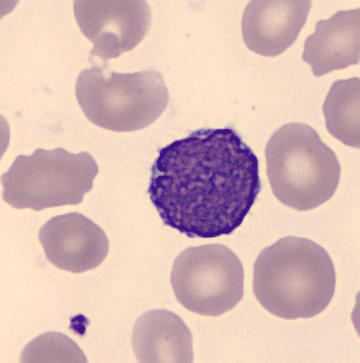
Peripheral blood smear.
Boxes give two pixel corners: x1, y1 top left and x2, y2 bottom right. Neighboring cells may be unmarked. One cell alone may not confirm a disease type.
Lymphocyte: x1=145 y1=123 x2=262 y2=240